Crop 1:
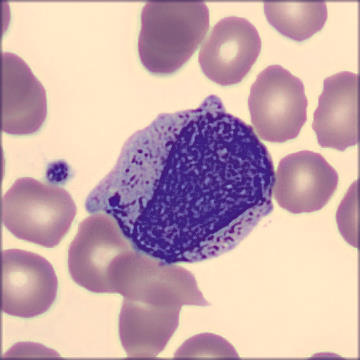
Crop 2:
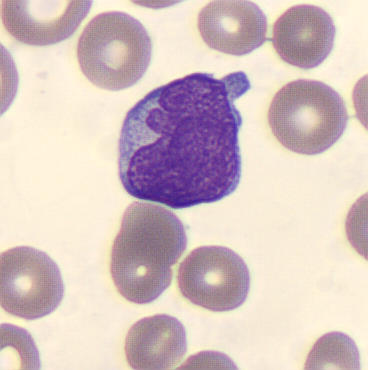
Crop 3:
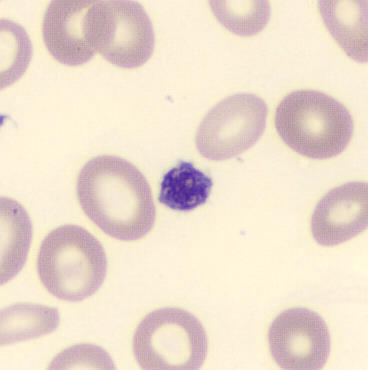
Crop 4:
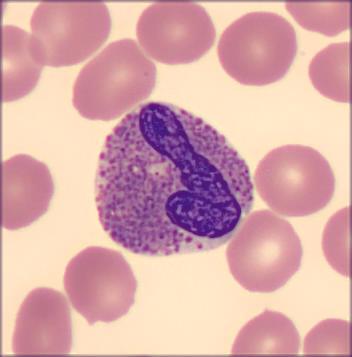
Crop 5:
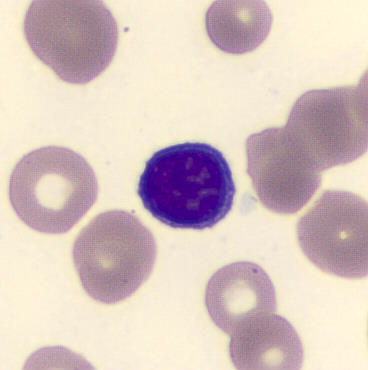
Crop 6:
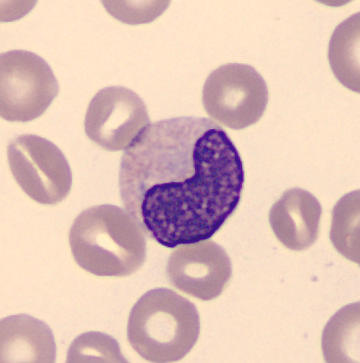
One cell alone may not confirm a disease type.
Cells from blood smears; they may come from different patients.
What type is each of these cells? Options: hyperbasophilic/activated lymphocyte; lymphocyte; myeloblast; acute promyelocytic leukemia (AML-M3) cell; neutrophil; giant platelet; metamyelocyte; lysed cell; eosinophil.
Crop 1: acute promyelocytic leukemia (AML-M3) cell
Crop 2: myeloblast
Crop 3: giant platelet
Crop 4: eosinophil
Crop 5: lymphocyte
Crop 6: metamyelocyte